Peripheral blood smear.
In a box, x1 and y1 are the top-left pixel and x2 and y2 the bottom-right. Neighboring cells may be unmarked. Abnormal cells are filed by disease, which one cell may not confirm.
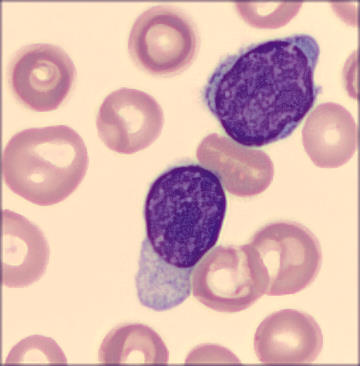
x1=132 y1=156 x2=227 y2=307: chronic lymphocytic leukemia cell
x1=203 y1=34 x2=319 y2=146: chronic lymphocytic leukemia cell